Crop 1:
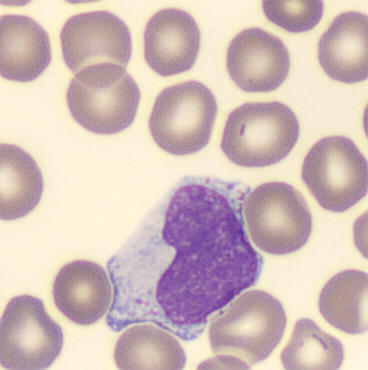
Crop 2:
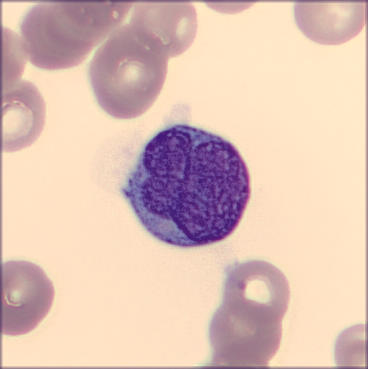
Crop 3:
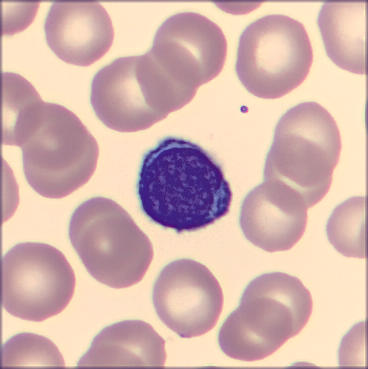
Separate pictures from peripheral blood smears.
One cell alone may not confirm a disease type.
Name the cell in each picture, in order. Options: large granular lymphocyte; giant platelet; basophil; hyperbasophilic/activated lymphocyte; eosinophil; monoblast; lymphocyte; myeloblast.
Crop 1: large granular lymphocyte
Crop 2: myeloblast
Crop 3: lymphocyte